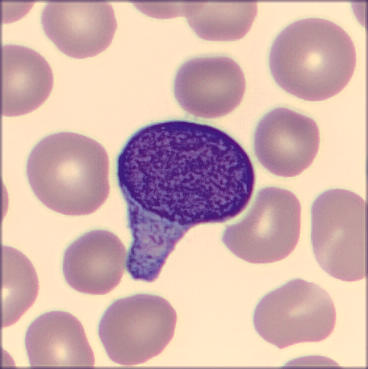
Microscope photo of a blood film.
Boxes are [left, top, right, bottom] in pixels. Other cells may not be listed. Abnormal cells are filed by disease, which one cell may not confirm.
Myeloblast: [113, 115, 254, 283]